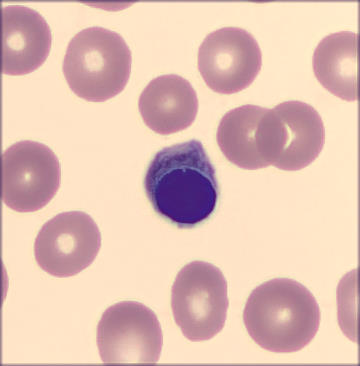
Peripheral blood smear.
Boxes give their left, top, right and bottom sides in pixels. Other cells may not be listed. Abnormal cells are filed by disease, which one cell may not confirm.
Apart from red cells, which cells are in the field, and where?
Erythroblast: left=142, top=139, right=221, bottom=227